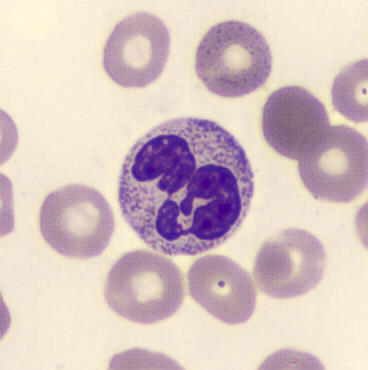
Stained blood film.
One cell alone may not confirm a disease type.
Neutrophil.